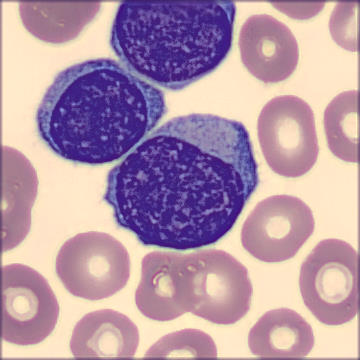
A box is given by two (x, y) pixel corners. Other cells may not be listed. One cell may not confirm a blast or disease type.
Microscope photo of a blood film.
(36, 57)-(166, 167): lymphocyte
(103, 113)-(260, 252): hyperbasophilic/activated lymphocyte